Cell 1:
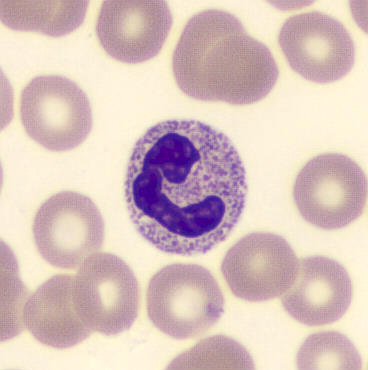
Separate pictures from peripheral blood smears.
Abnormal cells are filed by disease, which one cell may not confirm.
Neutrophil.
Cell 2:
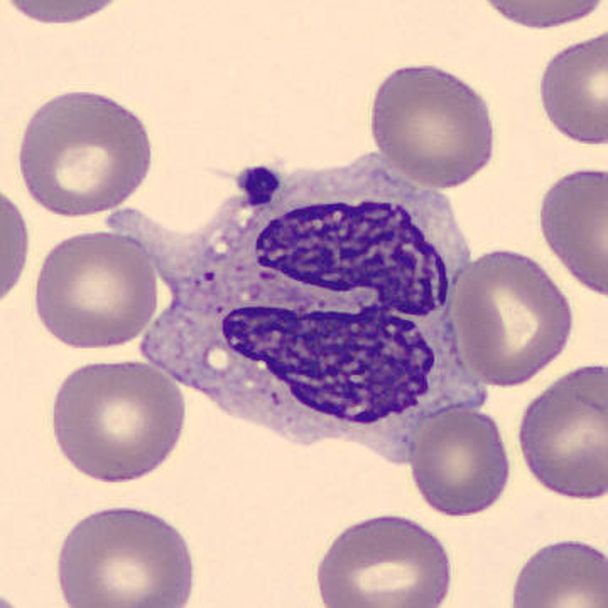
Monocyte.
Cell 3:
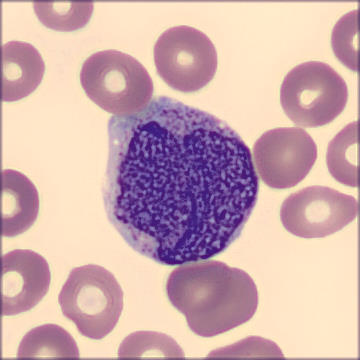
Acute promyelocytic leukemia (AML-M3) cell.